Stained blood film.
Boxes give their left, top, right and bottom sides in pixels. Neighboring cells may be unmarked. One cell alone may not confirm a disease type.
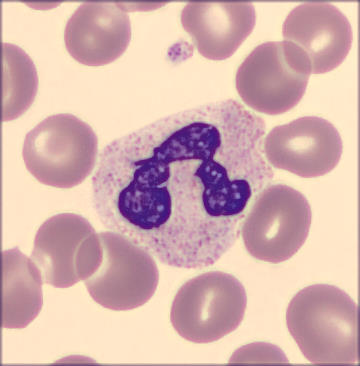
Neutrophil: left=90, top=99, right=272, bottom=270